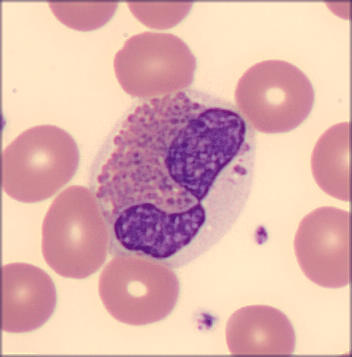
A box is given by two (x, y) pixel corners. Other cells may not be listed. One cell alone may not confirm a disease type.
Peripheral blood smear.
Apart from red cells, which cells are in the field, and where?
Eosinophil: (89, 85)-(257, 270)